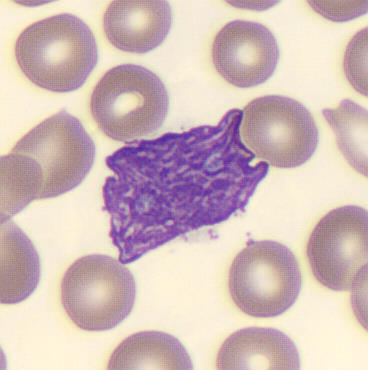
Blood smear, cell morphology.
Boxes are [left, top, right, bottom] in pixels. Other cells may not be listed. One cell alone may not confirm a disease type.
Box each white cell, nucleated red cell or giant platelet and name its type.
Lysed cell: [97, 113, 270, 267]